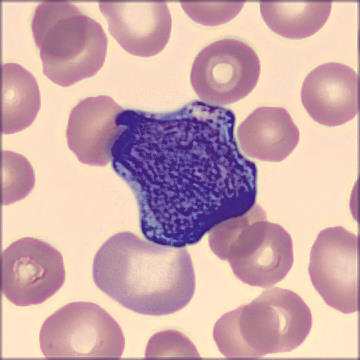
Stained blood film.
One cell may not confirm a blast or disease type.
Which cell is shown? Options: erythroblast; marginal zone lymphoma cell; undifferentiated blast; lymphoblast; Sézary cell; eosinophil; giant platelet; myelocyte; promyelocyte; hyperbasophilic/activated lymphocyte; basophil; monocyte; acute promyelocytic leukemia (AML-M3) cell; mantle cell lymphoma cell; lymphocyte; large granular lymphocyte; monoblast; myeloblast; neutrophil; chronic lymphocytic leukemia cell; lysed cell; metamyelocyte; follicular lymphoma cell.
The cell is a lymphoblast.